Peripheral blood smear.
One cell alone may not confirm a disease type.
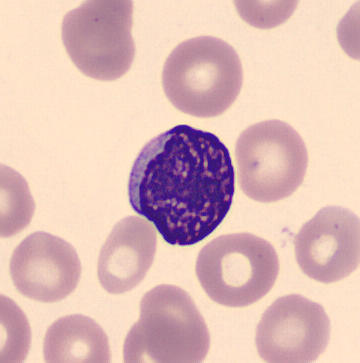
This is a lymphocyte.